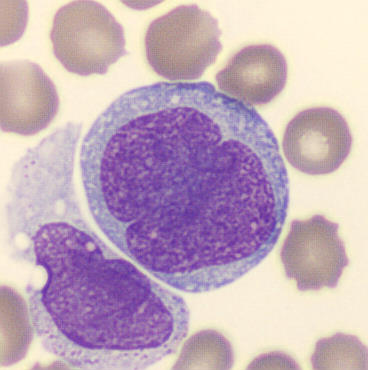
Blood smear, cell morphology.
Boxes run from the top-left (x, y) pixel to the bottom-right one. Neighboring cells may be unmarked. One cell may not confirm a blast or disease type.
(4, 208) to (190, 353): monoblast
(81, 76) to (290, 294): monoblast